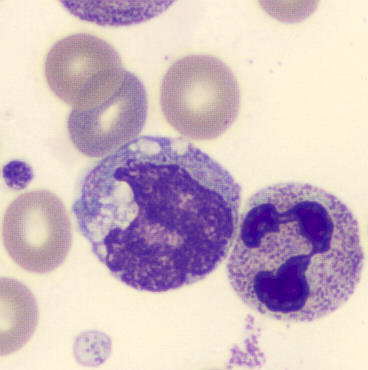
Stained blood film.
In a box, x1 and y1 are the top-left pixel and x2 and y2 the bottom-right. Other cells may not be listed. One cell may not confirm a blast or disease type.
x1=70 y1=133 x2=244 y2=295: monocyte